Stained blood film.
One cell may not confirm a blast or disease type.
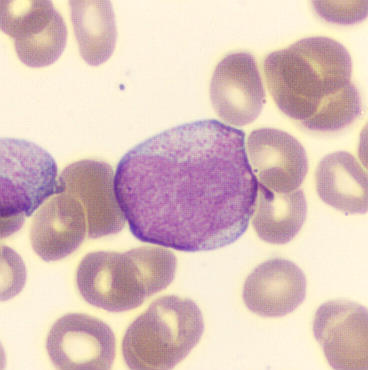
Acute promyelocytic leukemia (AML-M3) cell.